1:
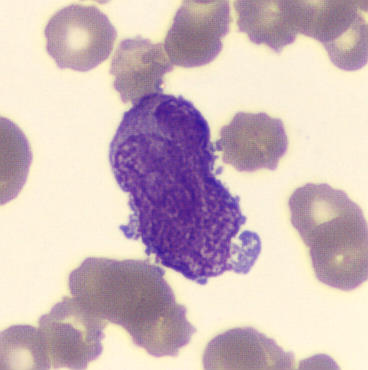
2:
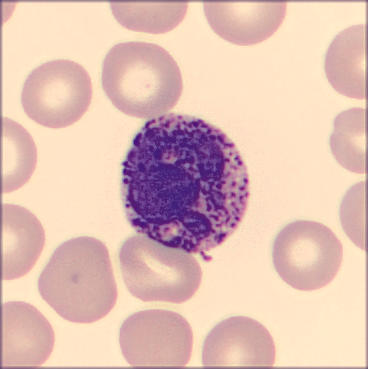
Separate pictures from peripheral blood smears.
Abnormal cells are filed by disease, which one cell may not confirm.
1: acute promyelocytic leukemia (AML-M3) cell
2: basophil